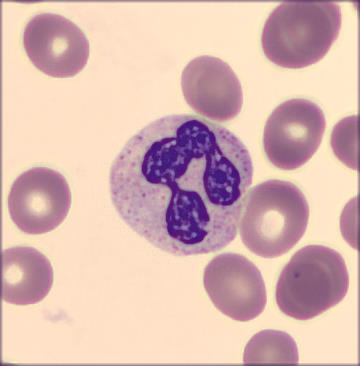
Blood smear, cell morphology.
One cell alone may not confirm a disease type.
This is a neutrophil.